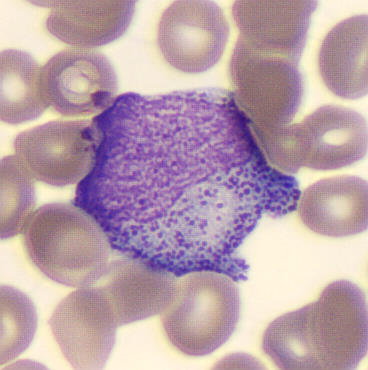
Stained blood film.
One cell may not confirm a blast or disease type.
This is a promyelocyte.